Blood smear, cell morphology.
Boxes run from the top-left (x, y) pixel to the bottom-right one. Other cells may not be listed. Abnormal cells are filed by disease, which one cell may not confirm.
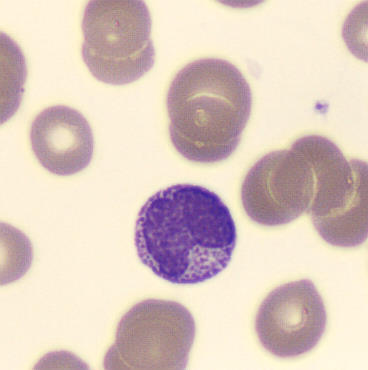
Basophil: (131, 177) to (240, 289)